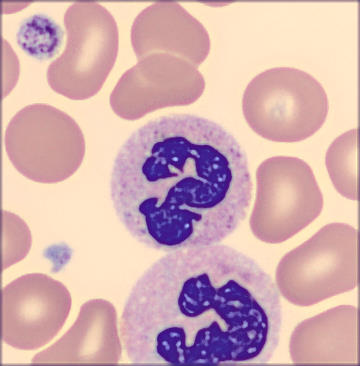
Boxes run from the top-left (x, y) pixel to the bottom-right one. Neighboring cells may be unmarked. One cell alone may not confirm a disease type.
Stained blood film.
Neutrophil: (109, 111) to (251, 254)
Neutrophil: (119, 242) to (282, 366)